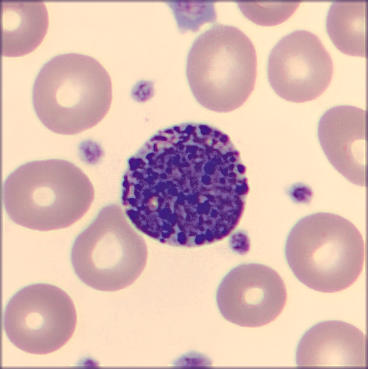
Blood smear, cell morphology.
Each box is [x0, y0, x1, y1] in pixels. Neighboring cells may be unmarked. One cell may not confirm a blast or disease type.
[120, 120, 251, 248]: basophil